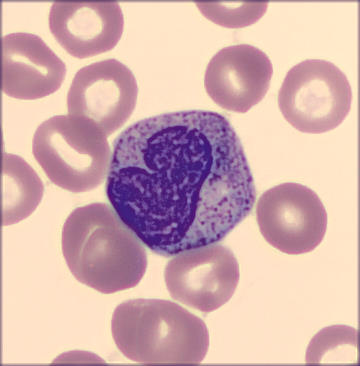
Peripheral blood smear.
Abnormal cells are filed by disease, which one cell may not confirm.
Metamyelocyte.